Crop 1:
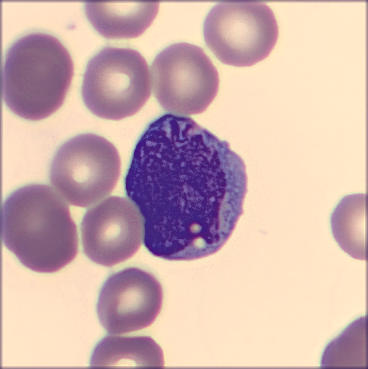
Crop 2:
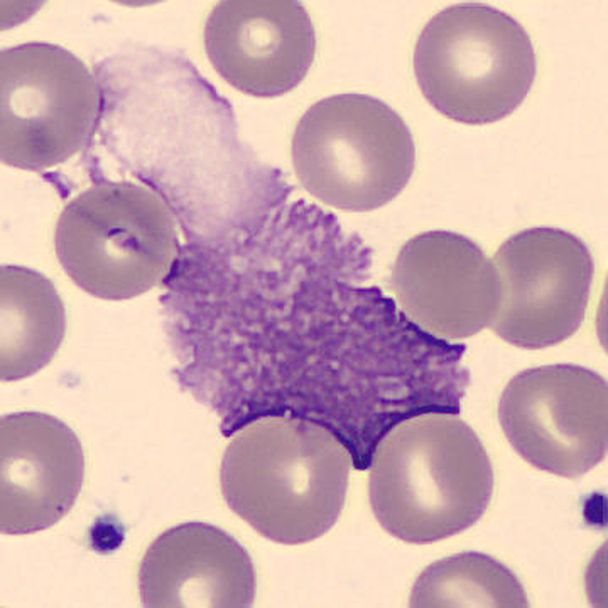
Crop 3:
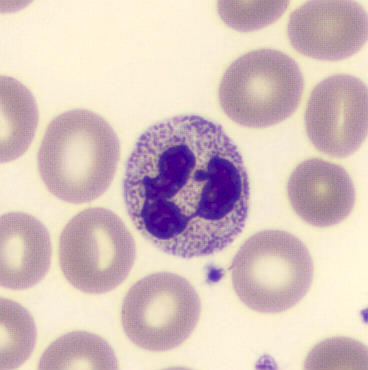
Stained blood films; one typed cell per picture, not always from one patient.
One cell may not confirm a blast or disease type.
Crop 1: lymphoblast
Crop 2: lysed cell
Crop 3: neutrophil